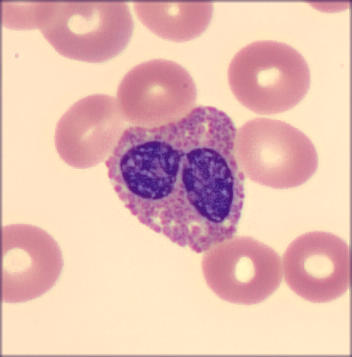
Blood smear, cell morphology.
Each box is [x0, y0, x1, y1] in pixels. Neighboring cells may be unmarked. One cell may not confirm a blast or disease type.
Eosinophil: [107, 105, 248, 254]